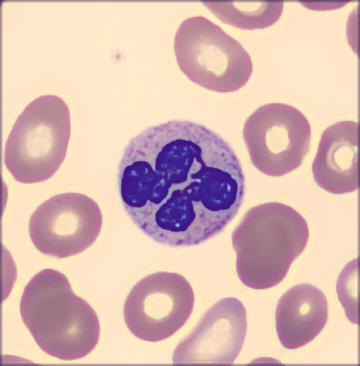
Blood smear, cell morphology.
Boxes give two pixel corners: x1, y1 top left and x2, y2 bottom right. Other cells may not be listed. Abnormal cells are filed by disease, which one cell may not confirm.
x1=116 y1=119 x2=246 y2=249: neutrophil